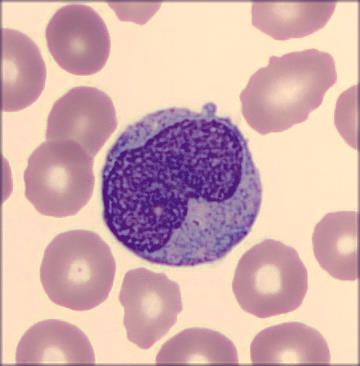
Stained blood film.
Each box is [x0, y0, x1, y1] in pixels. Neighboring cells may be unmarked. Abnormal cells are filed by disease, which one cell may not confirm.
Monocyte: [97, 103, 263, 268]